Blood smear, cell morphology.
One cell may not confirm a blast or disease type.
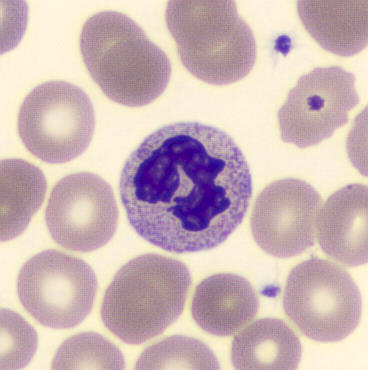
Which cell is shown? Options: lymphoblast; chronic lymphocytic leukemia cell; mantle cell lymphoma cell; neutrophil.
This is a neutrophil.